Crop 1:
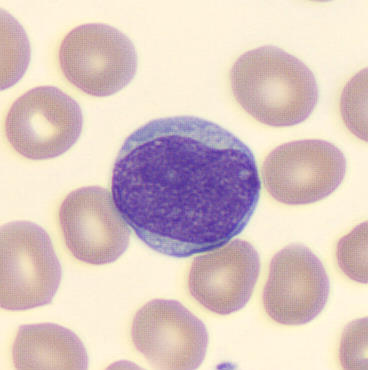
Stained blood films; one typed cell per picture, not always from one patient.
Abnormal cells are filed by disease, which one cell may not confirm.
Mantle cell lymphoma cell.
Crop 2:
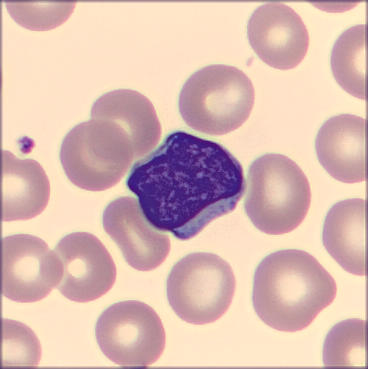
Chronic lymphocytic leukemia cell.